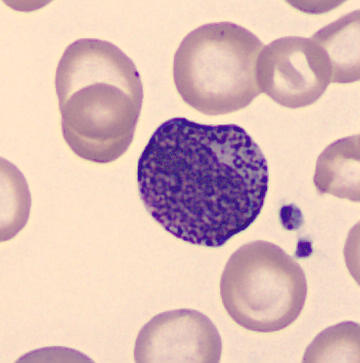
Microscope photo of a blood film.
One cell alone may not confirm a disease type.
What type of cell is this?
Promyelocyte.